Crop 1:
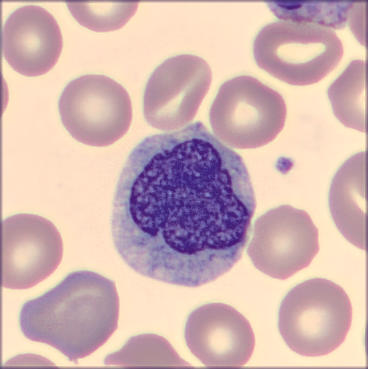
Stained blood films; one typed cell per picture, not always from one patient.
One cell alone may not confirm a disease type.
Monocyte.
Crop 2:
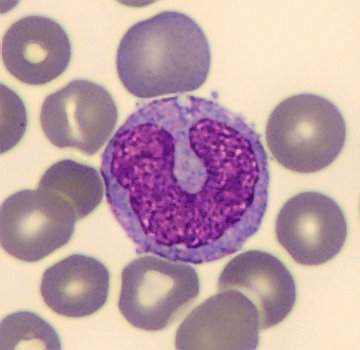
Monocyte.